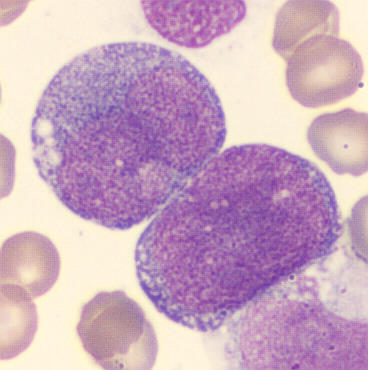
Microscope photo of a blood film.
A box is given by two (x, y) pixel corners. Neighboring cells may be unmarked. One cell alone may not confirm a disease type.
(31, 39)-(229, 232): monoblast
(135, 141)-(348, 343): monoblast